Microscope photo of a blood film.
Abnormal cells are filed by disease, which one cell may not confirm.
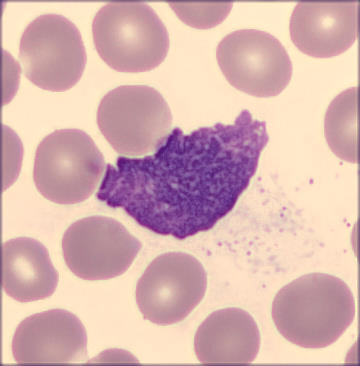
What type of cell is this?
Lysed cell.